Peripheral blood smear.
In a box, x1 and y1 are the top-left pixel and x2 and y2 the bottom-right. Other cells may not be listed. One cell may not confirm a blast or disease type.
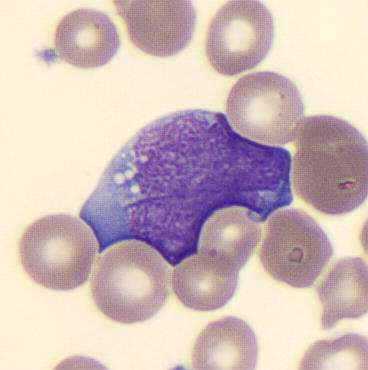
Undifferentiated blast: x1=82 y1=106 x2=291 y2=271